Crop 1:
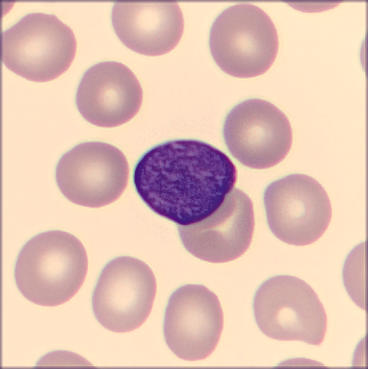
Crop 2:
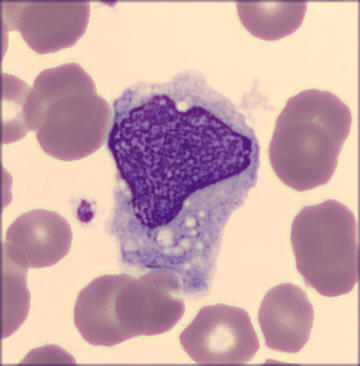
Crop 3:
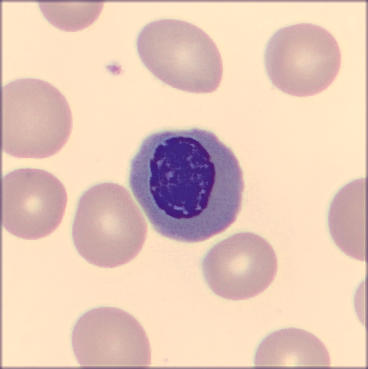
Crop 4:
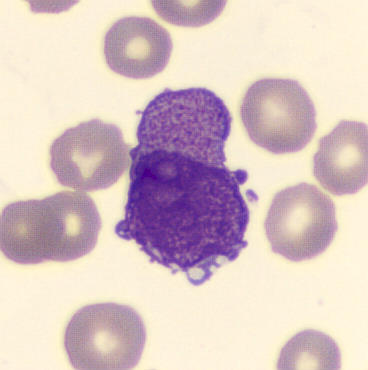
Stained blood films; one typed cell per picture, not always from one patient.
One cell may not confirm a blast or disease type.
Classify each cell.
Crop 1: follicular lymphoma cell
Crop 2: monocyte
Crop 3: erythroblast
Crop 4: acute promyelocytic leukemia (AML-M3) cell